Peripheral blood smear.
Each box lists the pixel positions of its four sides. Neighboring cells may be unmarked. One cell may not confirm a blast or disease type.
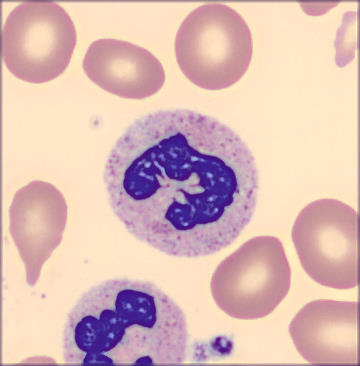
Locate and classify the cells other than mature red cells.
Neutrophil: left=63, top=277, right=188, bottom=366
Neutrophil: left=103, top=106, right=258, bottom=257